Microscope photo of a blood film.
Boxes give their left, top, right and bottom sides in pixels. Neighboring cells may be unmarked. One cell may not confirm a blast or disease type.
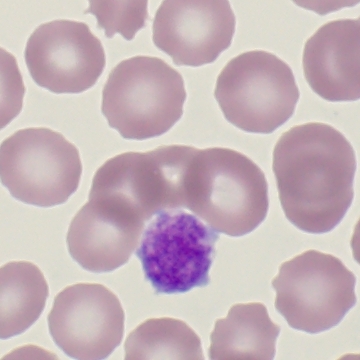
Giant platelet: left=136, top=208, right=218, bottom=295